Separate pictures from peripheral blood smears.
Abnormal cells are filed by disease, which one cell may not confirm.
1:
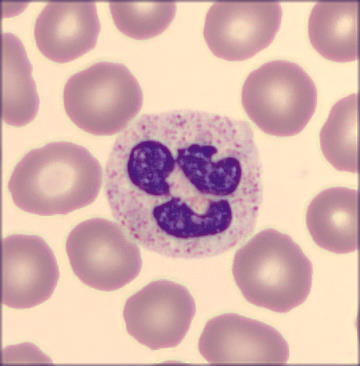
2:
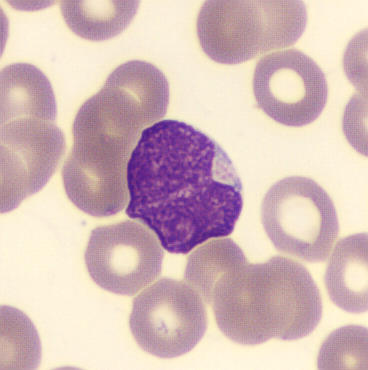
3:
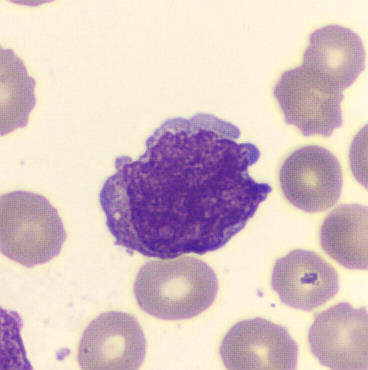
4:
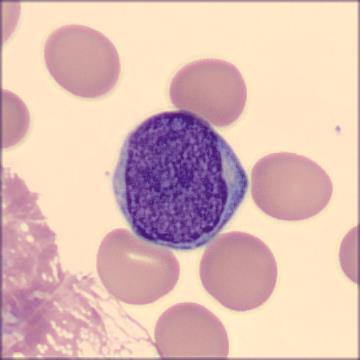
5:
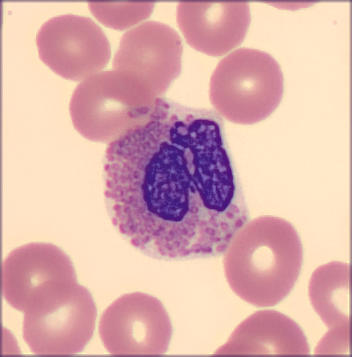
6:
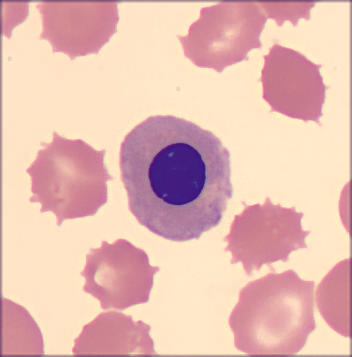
1: neutrophil
2: undifferentiated blast or myeloblast (labeled differently on repeated readings)
3: acute promyelocytic leukemia (AML-M3) cell
4: undifferentiated blast
5: eosinophil
6: erythroblast